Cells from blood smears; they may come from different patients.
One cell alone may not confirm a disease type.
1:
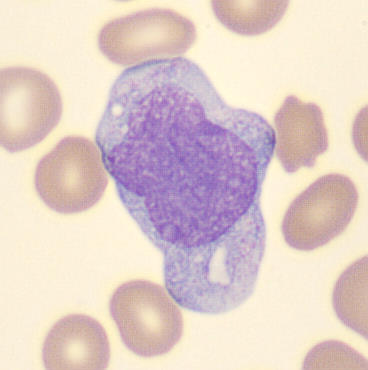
Monocyte.
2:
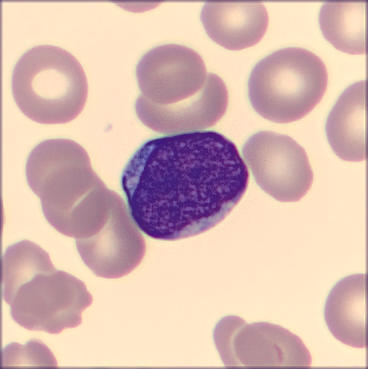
Lymphoblast.
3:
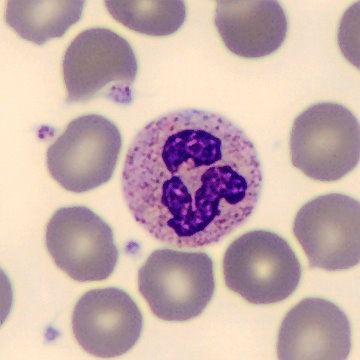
Neutrophil.
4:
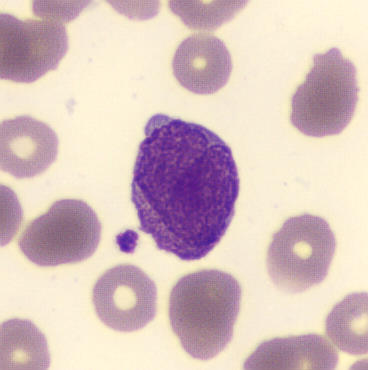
Acute promyelocytic leukemia (AML-M3) cell.
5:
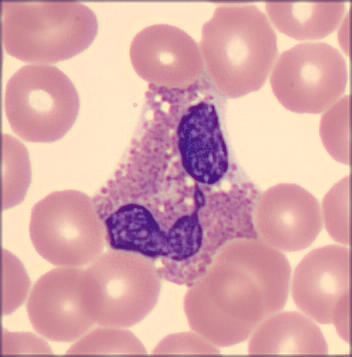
Eosinophil.
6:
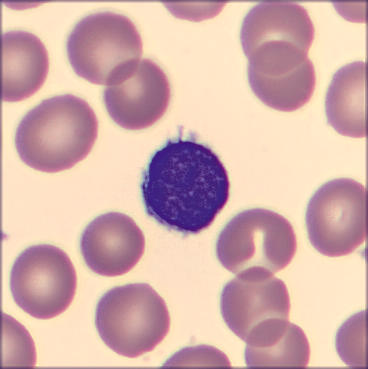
Lymphocyte.
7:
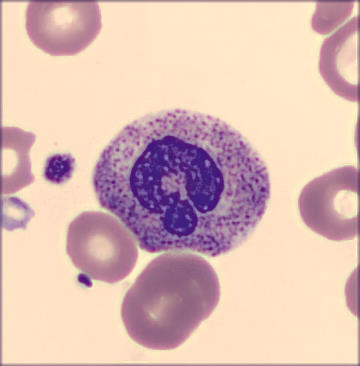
Neutrophil.
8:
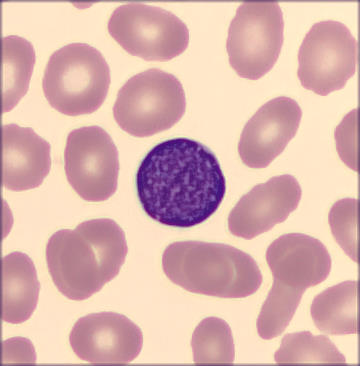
Lymphoblast.